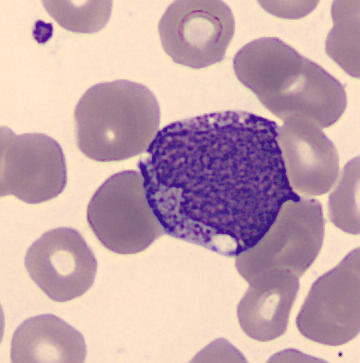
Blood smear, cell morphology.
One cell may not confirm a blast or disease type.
Promyelocyte.